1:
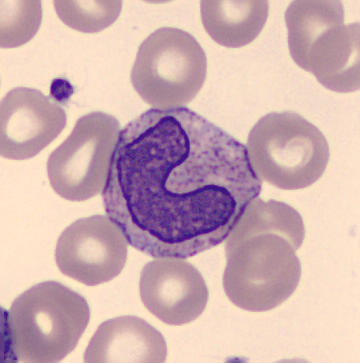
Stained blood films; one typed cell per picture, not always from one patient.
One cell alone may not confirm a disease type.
Metamyelocyte.
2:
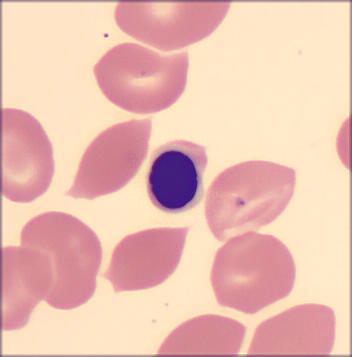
Erythroblast.
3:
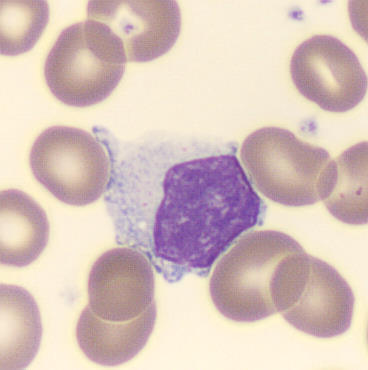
Large granular lymphocyte.
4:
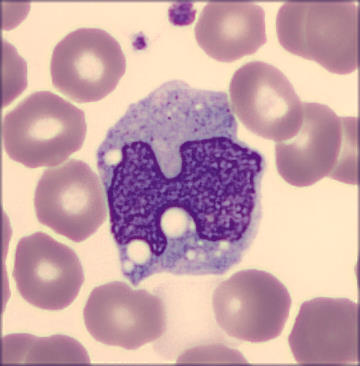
Monocyte.